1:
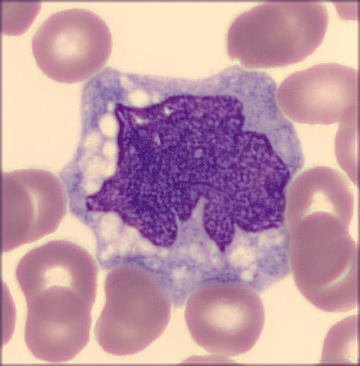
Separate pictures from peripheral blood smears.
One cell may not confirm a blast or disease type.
Monocyte.
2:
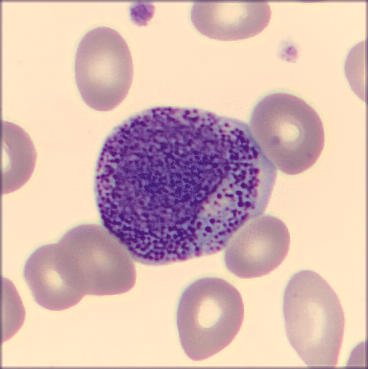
Myelocyte.
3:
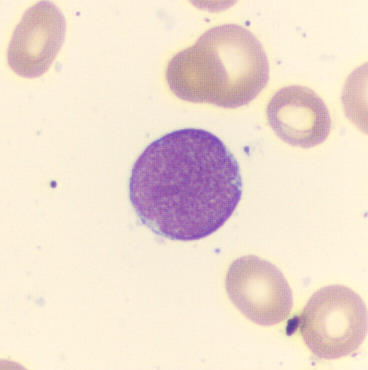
Lymphoblast.
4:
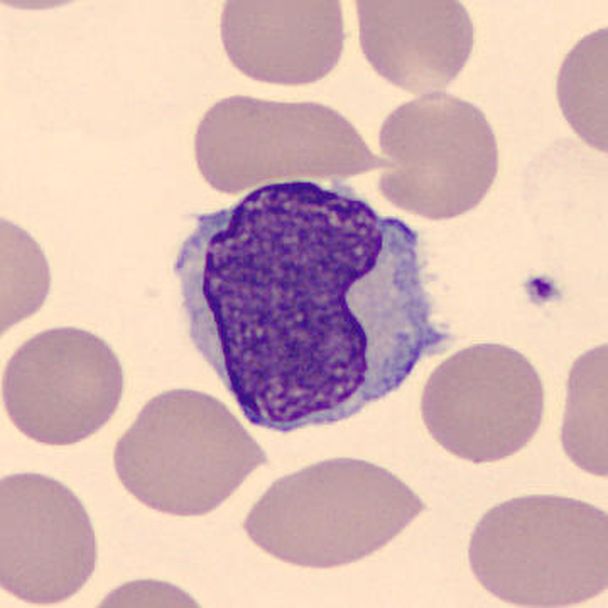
Marginal zone lymphoma cell.
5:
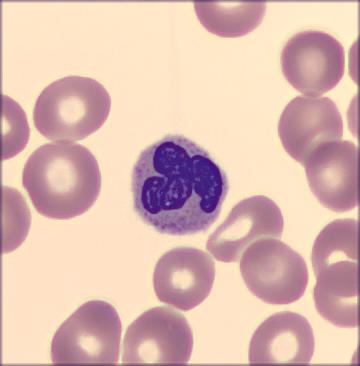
Neutrophil.
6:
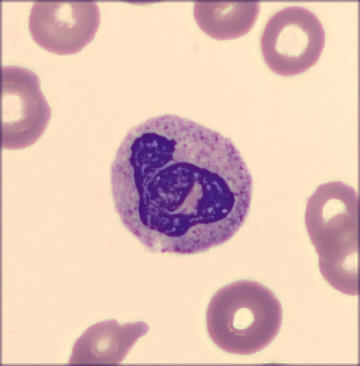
Neutrophil.